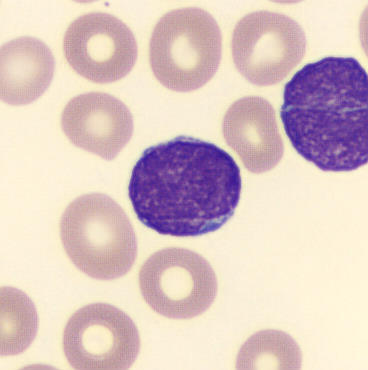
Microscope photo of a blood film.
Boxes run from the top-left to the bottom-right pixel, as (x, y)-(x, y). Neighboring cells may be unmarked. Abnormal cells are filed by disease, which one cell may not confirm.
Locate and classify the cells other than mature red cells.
Mantle cell lymphoma cell: (127, 133)-(243, 239)
Mantle cell lymphoma cell: (278, 52)-(368, 174)